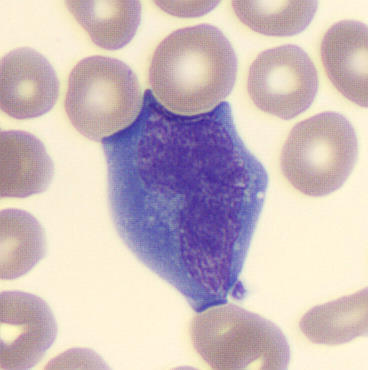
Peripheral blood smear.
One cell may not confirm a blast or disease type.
This is a hyperbasophilic/activated lymphocyte.